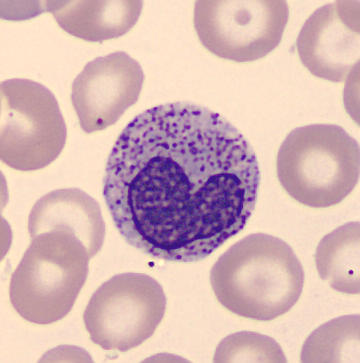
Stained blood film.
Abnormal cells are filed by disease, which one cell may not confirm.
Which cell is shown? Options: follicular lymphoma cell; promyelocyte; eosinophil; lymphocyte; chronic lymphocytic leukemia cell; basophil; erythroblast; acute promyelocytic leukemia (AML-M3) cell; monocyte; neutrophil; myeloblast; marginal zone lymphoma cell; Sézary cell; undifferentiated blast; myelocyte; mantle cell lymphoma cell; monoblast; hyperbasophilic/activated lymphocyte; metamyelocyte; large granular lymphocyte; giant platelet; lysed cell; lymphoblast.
Metamyelocyte.